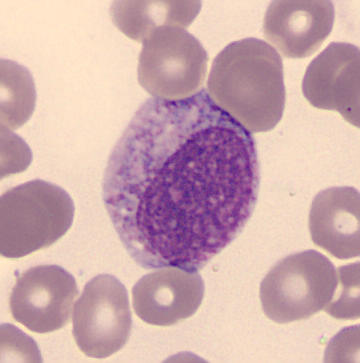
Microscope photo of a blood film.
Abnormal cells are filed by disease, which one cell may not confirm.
Myelocyte.